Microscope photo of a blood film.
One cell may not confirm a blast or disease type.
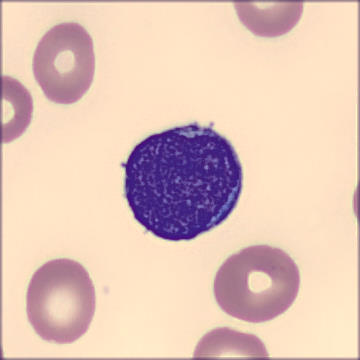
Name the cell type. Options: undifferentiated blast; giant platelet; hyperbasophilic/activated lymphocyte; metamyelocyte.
This is an undifferentiated blast.